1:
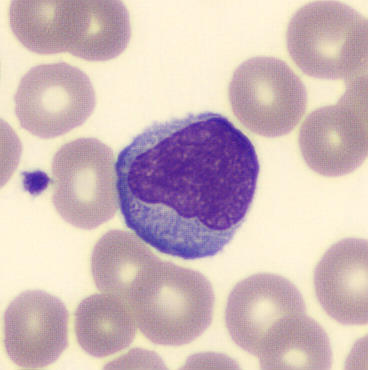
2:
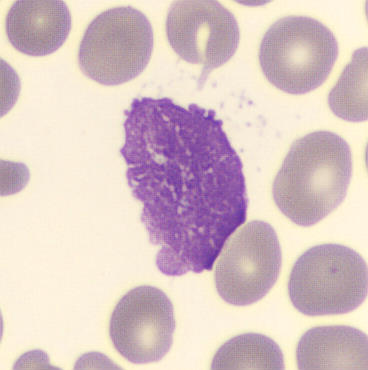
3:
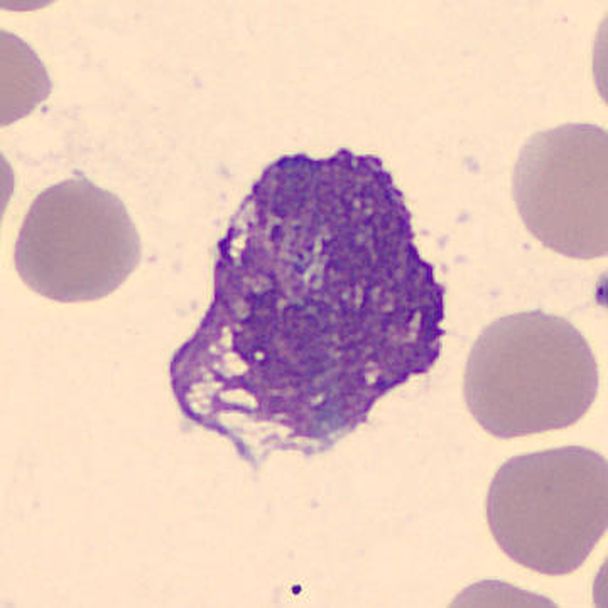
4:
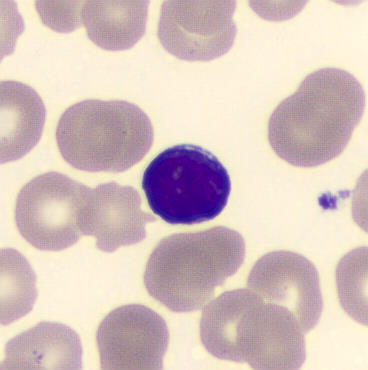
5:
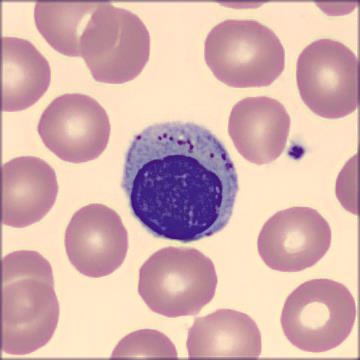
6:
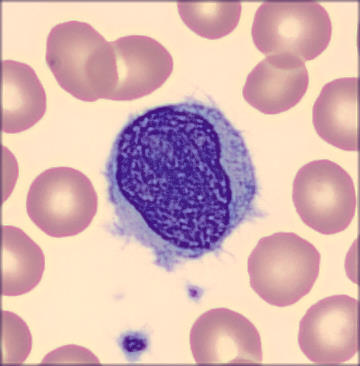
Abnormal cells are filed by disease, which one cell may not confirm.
Cells from blood smears; they may come from different patients.
1: hyperbasophilic/activated lymphocyte
2: lysed cell
3: lysed cell
4: chronic lymphocytic leukemia cell
5: large granular lymphocyte
6: marginal zone lymphoma cell